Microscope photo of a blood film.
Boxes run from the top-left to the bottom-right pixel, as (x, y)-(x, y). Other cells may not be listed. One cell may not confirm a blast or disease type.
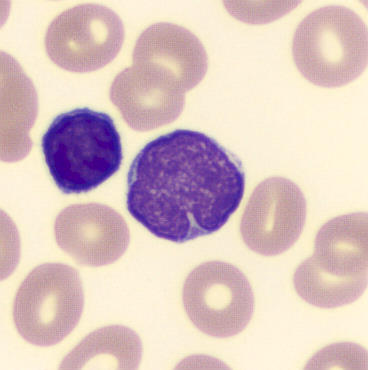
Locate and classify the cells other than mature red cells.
Lymphocyte: (40, 104)-(123, 195)
Mantle cell lymphoma cell: (125, 126)-(247, 244)